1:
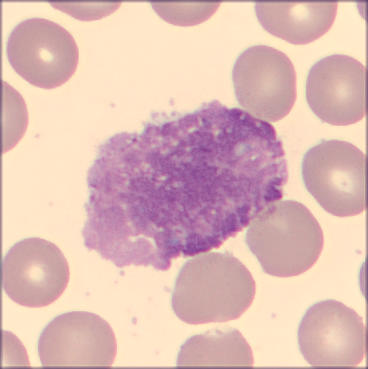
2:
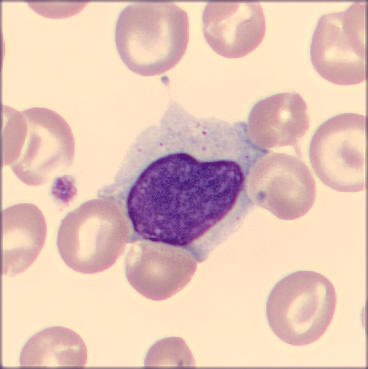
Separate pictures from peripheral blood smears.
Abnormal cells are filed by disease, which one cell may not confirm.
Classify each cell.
1: lysed cell
2: large granular lymphocyte